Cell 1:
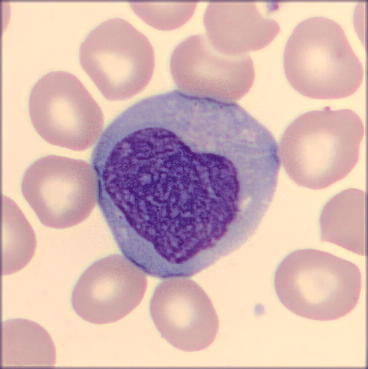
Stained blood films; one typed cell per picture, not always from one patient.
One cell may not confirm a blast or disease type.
Hyperbasophilic/activated lymphocyte.
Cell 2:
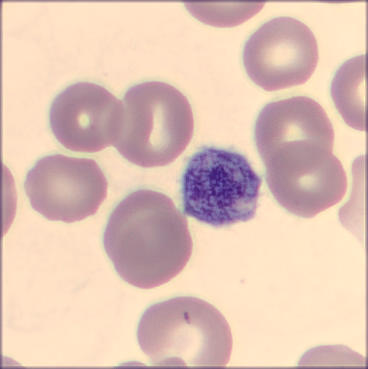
Giant platelet.
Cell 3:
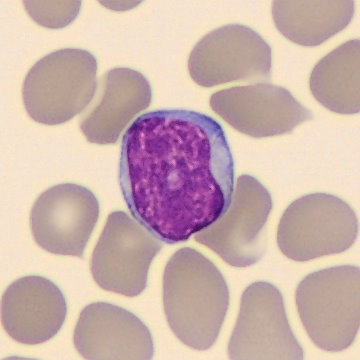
Chronic lymphocytic leukemia cell.
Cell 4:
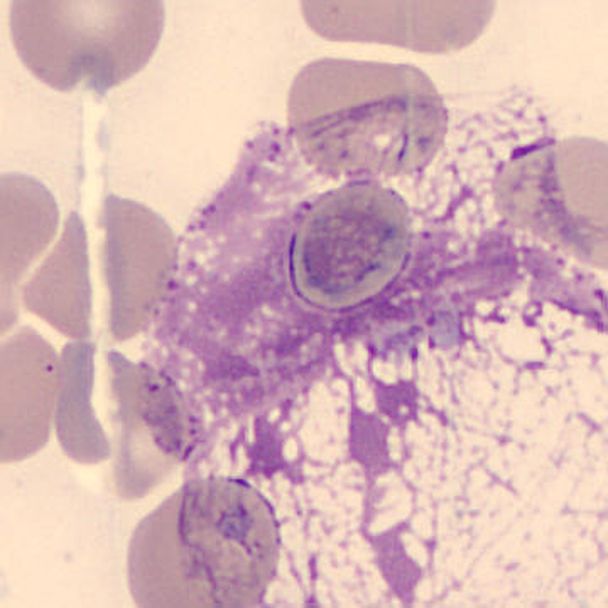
Lysed cell.
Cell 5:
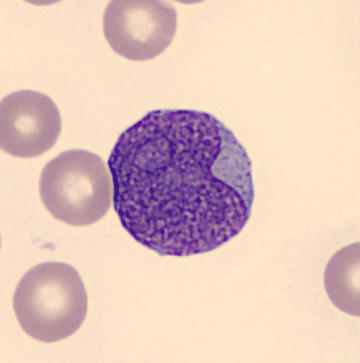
Myeloblast.
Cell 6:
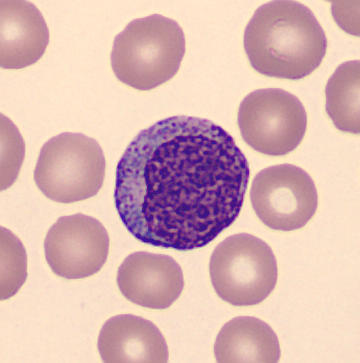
Myelocyte.